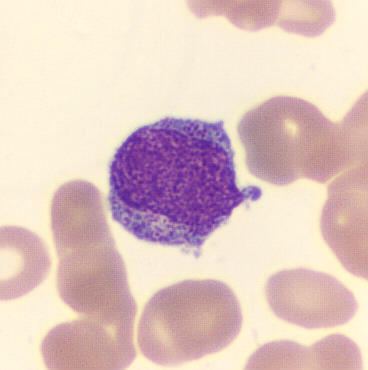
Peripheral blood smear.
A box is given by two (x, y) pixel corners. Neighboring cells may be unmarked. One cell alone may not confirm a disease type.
Acute promyelocytic leukemia (AML-M3) cell: (104, 113)-(242, 254)